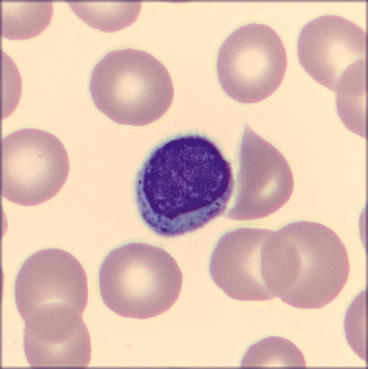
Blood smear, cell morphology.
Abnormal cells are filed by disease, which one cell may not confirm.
Classified as a lymphocyte.